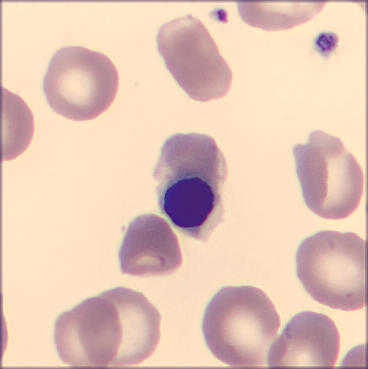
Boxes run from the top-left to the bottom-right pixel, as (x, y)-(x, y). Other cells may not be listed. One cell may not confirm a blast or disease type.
Microscope photo of a blood film.
Erythroblast: (153, 133)-(226, 240)